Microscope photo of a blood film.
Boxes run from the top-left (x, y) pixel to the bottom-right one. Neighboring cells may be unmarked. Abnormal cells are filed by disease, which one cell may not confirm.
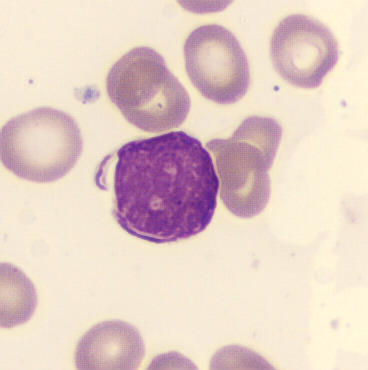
(108, 129) to (220, 246): lymphoblast